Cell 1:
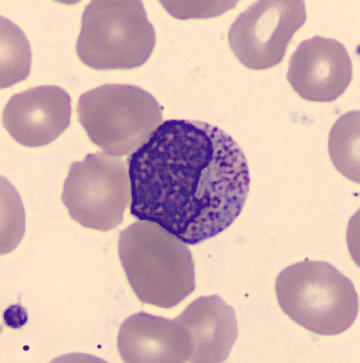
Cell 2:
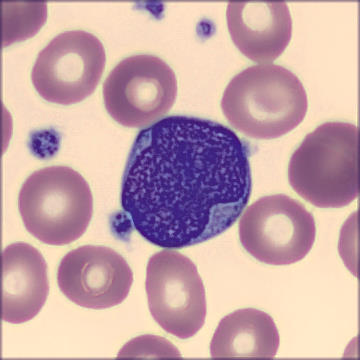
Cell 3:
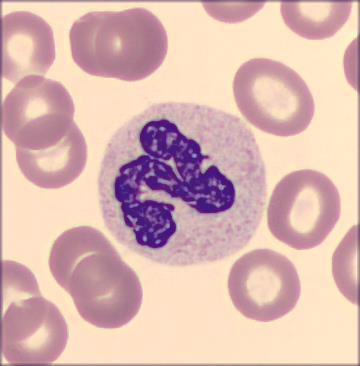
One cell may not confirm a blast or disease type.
Cells from blood smears; they may come from different patients.
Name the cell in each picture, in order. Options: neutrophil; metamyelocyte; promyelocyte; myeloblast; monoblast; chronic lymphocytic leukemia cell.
Cell 1: metamyelocyte
Cell 2: myeloblast
Cell 3: neutrophil